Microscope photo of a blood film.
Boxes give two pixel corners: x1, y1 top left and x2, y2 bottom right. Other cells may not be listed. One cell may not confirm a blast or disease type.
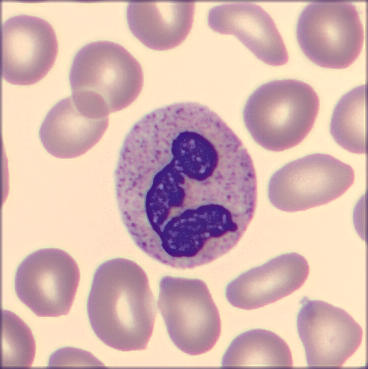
x1=112 y1=101 x2=259 y2=271: neutrophil